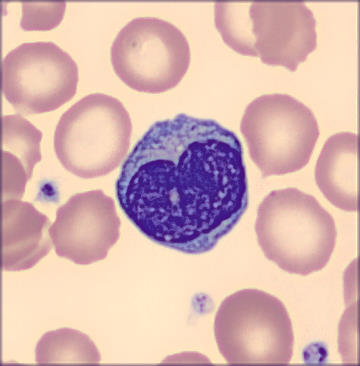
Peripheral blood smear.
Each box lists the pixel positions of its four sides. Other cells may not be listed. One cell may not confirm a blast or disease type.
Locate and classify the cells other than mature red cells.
Follicular lymphoma cell: left=115, top=112, right=251, bottom=257